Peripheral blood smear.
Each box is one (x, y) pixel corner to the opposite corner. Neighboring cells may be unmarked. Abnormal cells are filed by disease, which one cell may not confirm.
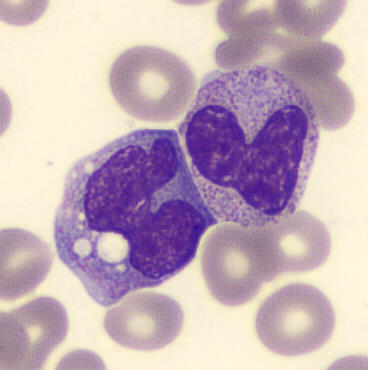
Monocyte: (50, 124) to (215, 305)